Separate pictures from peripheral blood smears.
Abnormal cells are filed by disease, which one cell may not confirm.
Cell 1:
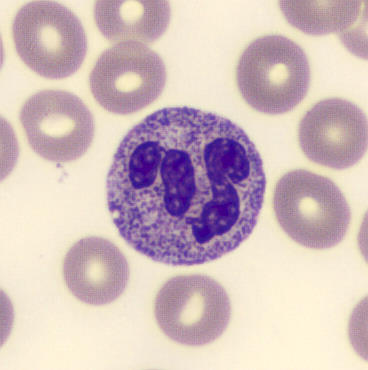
Neutrophil.
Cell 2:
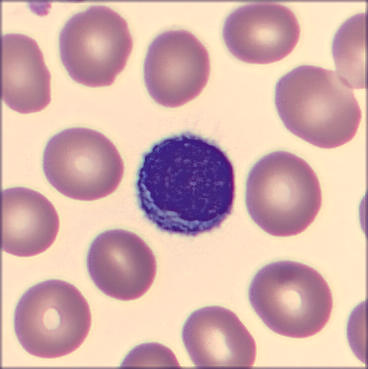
Lymphocyte.
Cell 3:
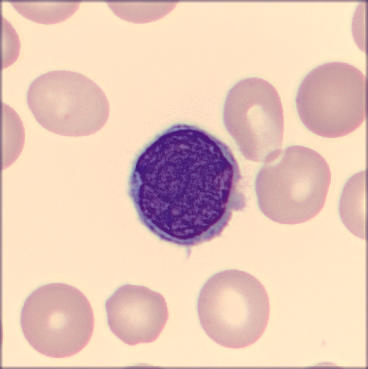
Sézary cell.